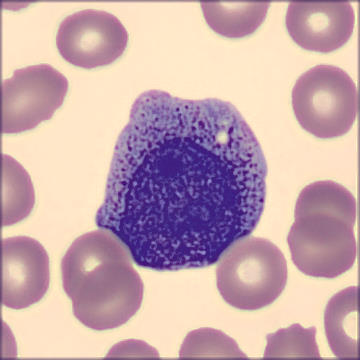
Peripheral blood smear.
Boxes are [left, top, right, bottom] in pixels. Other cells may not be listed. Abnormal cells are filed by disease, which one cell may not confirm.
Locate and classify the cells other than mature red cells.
Acute promyelocytic leukemia (AML-M3) cell: [93, 88, 270, 272]